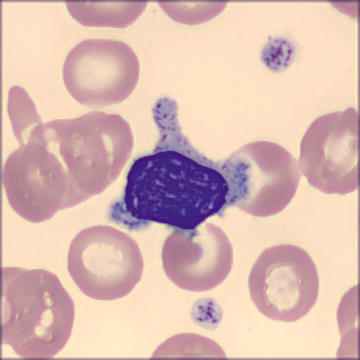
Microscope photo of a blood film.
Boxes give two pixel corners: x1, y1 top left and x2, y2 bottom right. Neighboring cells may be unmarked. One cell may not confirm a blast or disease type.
Large granular lymphocyte: x1=114 y1=114 x2=227 y2=216